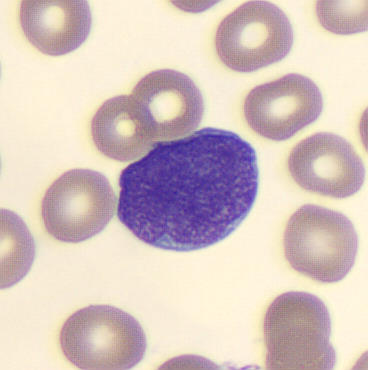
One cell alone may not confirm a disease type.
Blood smear, cell morphology.
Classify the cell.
Undifferentiated blast.